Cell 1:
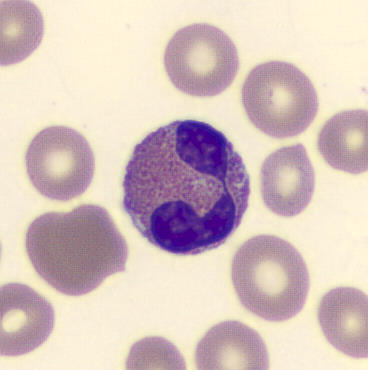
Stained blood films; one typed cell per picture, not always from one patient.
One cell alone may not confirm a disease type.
Eosinophil.
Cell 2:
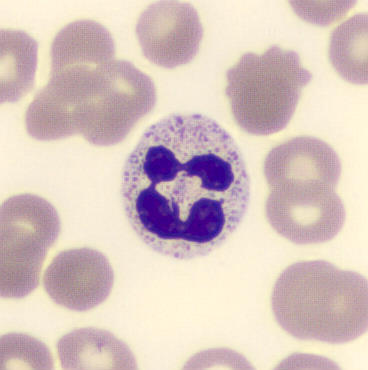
Neutrophil.
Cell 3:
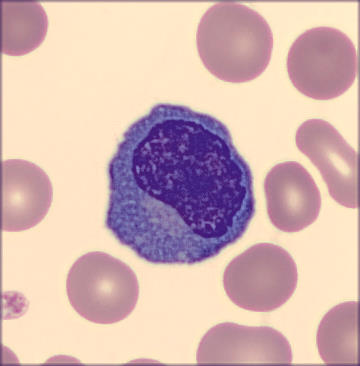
Hyperbasophilic/activated lymphocyte.
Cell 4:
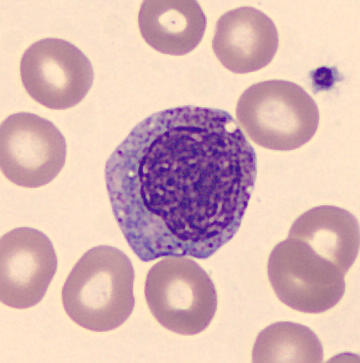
Myelocyte.
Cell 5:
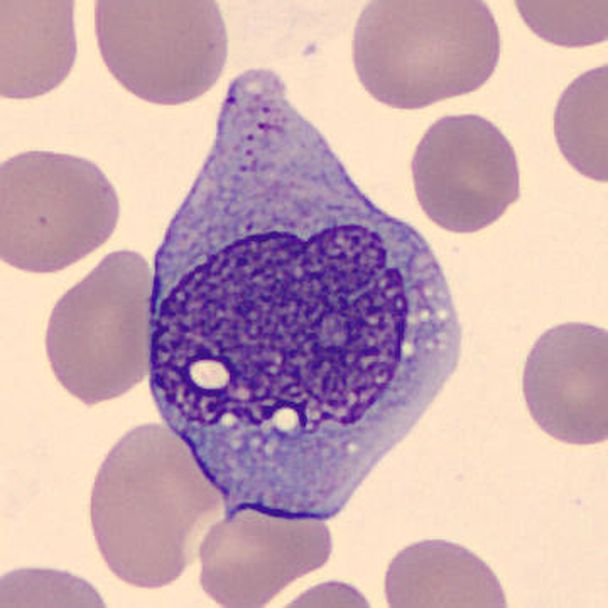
Monocyte.
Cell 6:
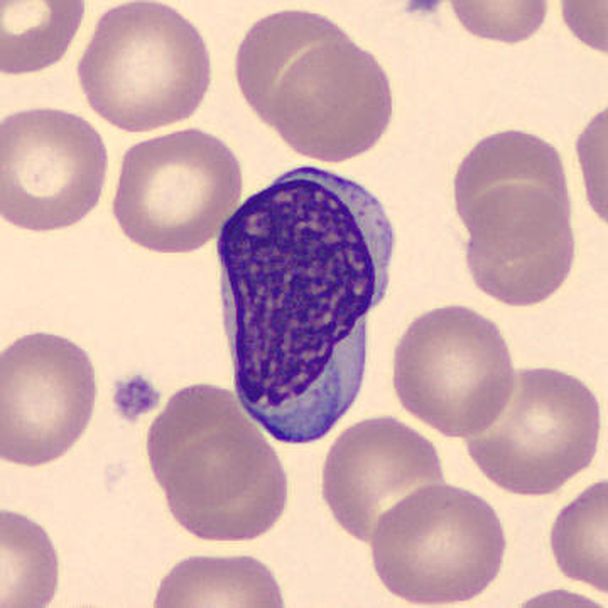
Marginal zone lymphoma cell.